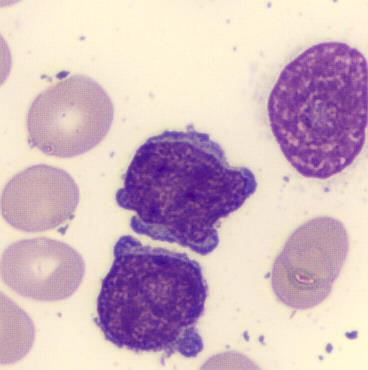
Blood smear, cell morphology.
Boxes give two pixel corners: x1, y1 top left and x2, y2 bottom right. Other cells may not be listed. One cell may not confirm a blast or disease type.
3 cells are marked: lymphoblast (2) and lysed cell (1).
Lymphoblast: x1=92 y1=236 x2=209 y2=355
Lymphoblast: x1=114 y1=125 x2=257 y2=257
Lysed cell: x1=259 y1=22 x2=368 y2=177